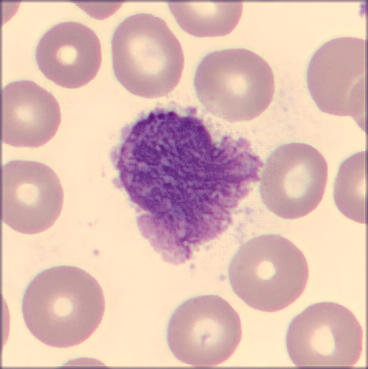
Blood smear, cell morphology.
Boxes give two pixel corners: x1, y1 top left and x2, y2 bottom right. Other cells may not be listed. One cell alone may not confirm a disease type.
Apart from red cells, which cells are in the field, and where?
Lysed cell: x1=110 y1=106 x2=260 y2=264